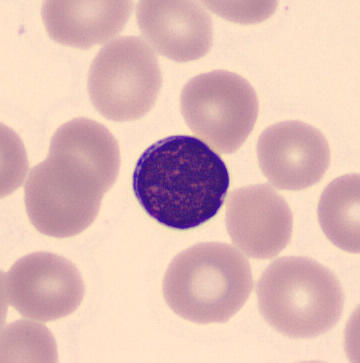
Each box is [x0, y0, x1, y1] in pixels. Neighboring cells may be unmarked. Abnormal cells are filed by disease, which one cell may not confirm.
Stained blood film.
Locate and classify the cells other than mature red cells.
Chronic lymphocytic leukemia cell: [130, 133, 229, 231]